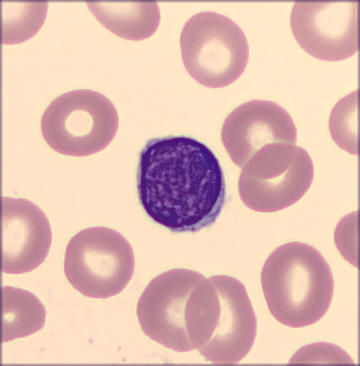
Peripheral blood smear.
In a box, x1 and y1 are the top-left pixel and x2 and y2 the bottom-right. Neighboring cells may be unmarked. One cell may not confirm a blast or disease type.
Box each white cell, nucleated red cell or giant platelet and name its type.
Chronic lymphocytic leukemia cell: x1=133 y1=134 x2=226 y2=234